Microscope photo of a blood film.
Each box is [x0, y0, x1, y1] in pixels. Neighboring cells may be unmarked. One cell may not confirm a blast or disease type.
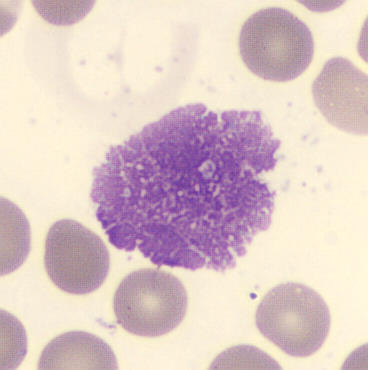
[87, 99, 282, 276]: lysed cell